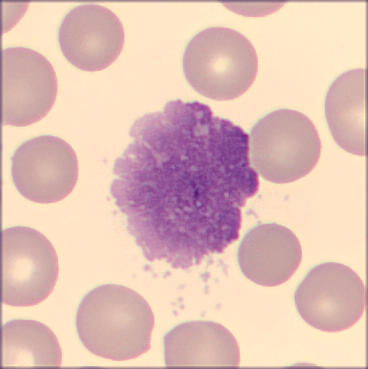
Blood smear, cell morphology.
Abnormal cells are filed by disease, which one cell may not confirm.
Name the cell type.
This is a lysed cell.